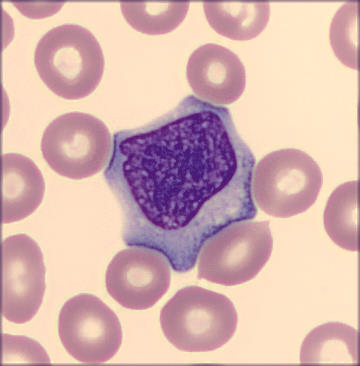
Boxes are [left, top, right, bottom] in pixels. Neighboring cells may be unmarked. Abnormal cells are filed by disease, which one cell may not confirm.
Peripheral blood smear.
Hyperbasophilic/activated lymphocyte: [103, 96, 256, 272]